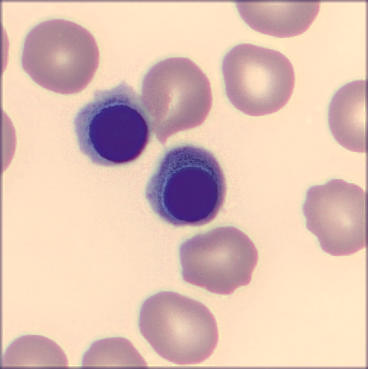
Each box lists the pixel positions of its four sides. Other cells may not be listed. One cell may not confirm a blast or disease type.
Blood smear, cell morphology.
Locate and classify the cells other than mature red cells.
Erythroblast: left=71, top=86, right=151, bottom=166
Erythroblast: left=143, top=144, right=228, bottom=227